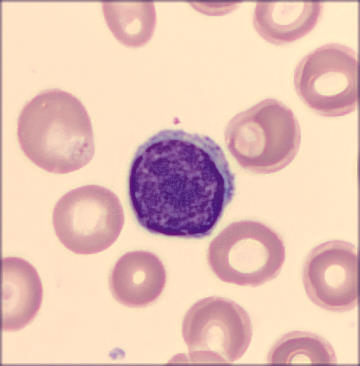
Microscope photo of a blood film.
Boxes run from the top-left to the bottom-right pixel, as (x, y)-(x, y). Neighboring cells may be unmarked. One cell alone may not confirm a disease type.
Chronic lymphocytic leukemia cell: (125, 127)-(235, 239)